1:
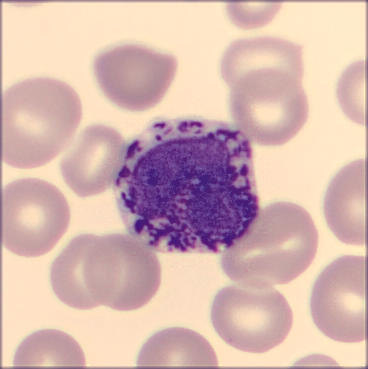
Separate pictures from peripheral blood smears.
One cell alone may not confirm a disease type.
Basophil.
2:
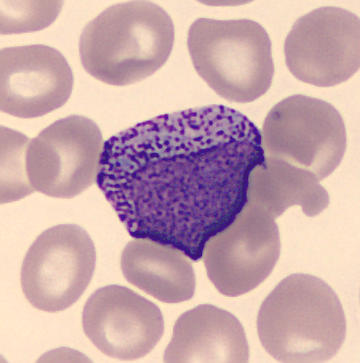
Large granular lymphocyte.